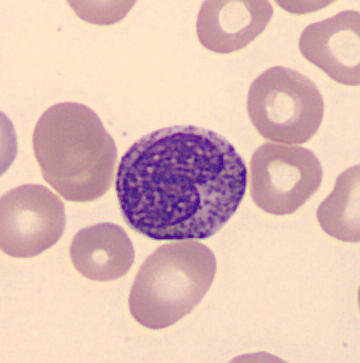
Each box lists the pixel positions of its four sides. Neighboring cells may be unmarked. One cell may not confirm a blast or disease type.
Microscope photo of a blood film.
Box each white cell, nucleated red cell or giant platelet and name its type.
Metamyelocyte: left=114, top=121, right=248, bottom=244